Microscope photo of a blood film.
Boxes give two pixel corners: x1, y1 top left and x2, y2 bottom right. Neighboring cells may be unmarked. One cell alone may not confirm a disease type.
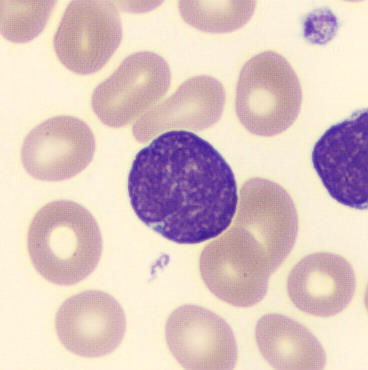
x1=125 y1=128 x2=239 y2=246: mantle cell lymphoma cell